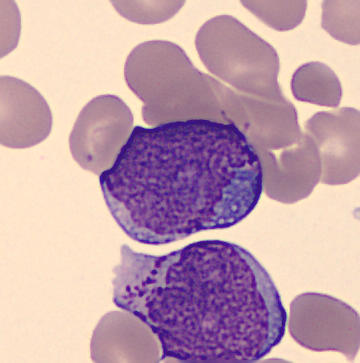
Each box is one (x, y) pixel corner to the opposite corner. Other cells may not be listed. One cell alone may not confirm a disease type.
Microscope photo of a blood film.
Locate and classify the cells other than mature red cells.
Myeloblast: (101, 81) to (262, 246)
Myeloblast: (129, 236) to (287, 362)